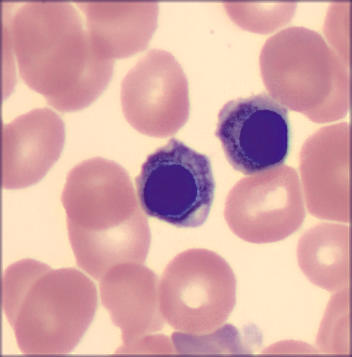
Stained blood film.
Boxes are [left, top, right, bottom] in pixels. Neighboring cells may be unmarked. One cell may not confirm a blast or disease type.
Erythroblast: [136, 138, 216, 228]
Erythroblast: [215, 94, 292, 173]